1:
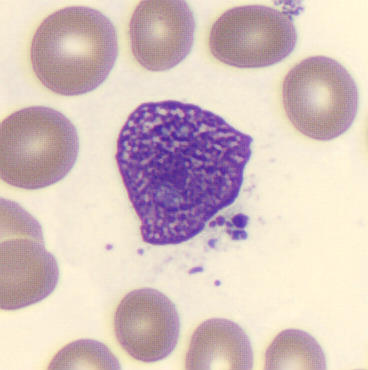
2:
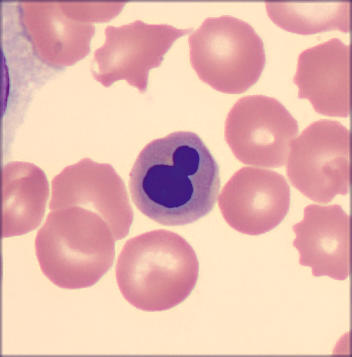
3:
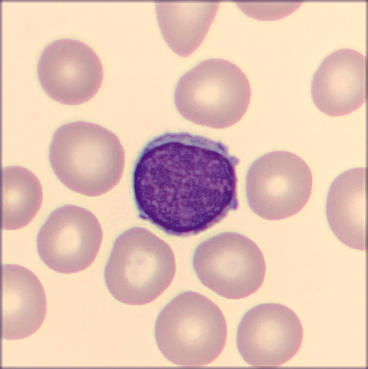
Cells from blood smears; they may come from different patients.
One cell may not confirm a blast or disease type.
1: lysed cell
2: erythroblast
3: marginal zone lymphoma cell